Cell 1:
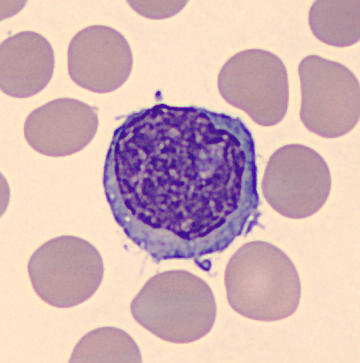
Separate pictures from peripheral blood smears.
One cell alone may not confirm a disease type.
Mantle cell lymphoma cell.
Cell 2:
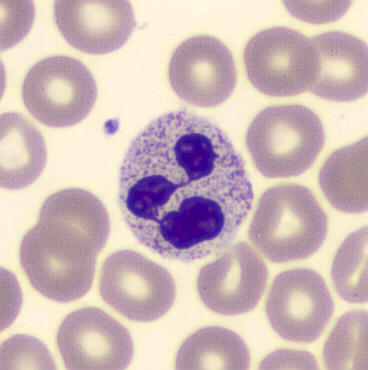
Neutrophil.
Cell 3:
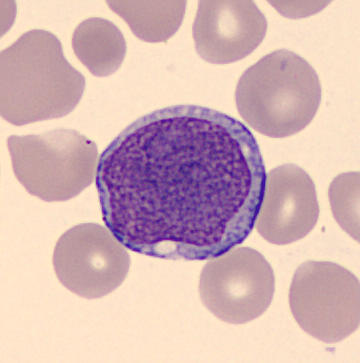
Monoblast.
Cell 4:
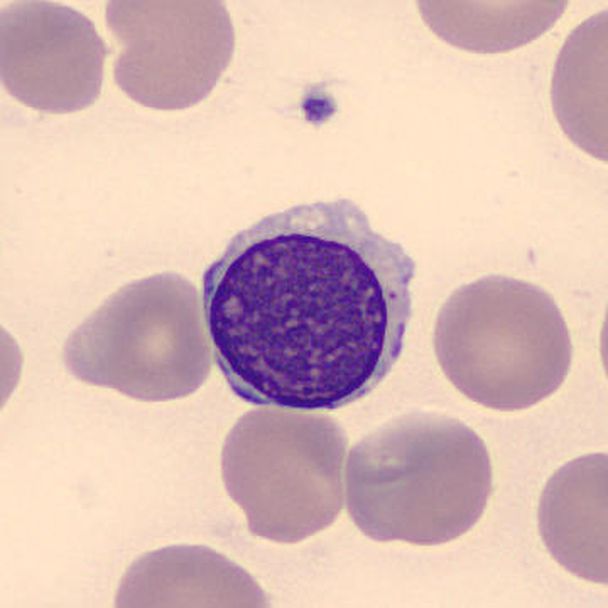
Marginal zone lymphoma cell.